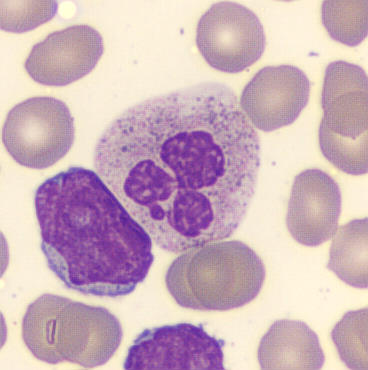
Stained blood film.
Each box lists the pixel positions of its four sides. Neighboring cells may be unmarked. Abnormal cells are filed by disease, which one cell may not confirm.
Neutrophil: left=93, top=82, right=264, bottom=257